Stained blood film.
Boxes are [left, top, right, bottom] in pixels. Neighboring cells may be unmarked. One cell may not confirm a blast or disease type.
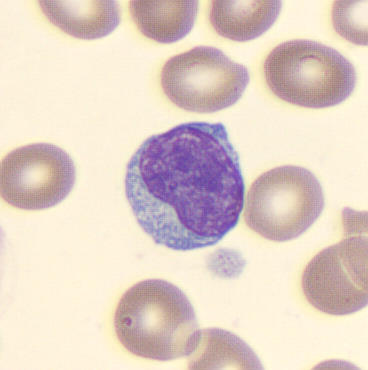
Chronic lymphocytic leukemia cell: [122, 118, 249, 253]